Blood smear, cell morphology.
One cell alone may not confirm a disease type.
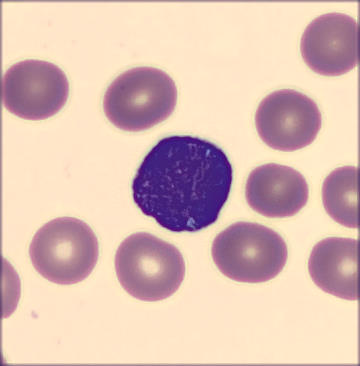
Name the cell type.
This is a follicular lymphoma cell.